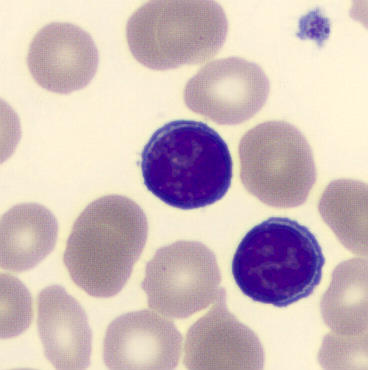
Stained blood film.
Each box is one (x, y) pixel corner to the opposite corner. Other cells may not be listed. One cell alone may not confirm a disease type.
(137, 117) to (233, 210): chronic lymphocytic leukemia cell
(230, 213) to (324, 308): chronic lymphocytic leukemia cell